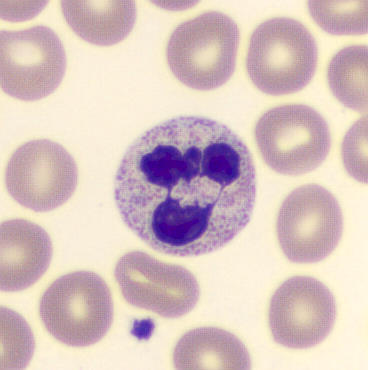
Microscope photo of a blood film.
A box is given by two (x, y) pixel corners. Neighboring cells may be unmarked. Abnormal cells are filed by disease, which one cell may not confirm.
(111, 113)-(260, 261): neutrophil